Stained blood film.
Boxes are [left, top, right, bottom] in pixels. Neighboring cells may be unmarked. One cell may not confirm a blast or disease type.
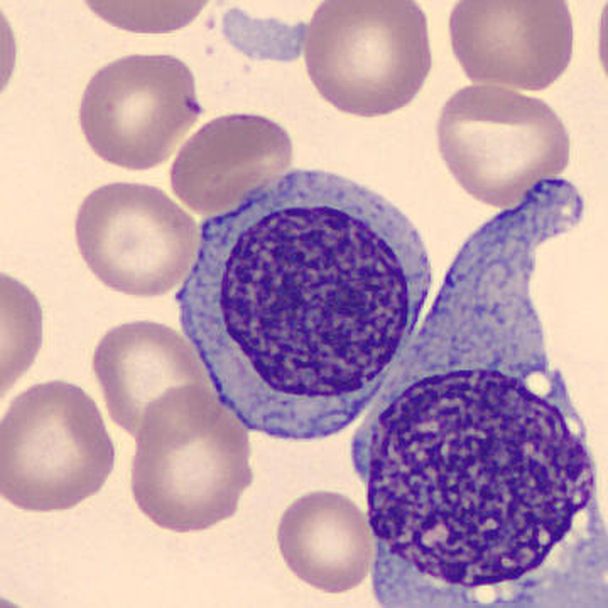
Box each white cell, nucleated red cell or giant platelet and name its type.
Monoblast: [177, 169, 431, 441]
Monoblast: [346, 173, 605, 608]